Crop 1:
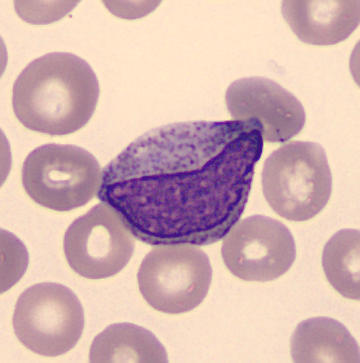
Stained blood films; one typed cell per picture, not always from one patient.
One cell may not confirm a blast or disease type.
Myelocyte.
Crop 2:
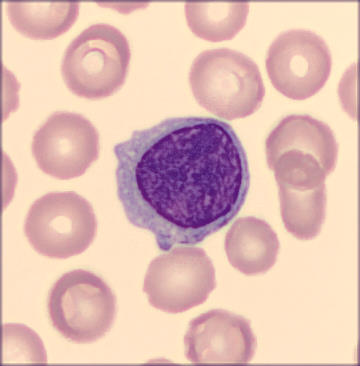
Lymphocyte.
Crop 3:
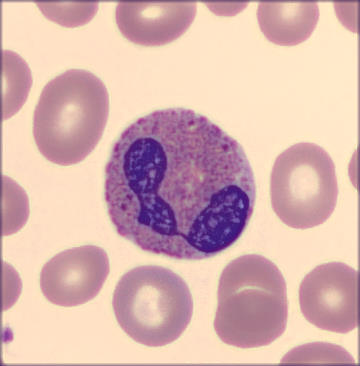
Eosinophil.
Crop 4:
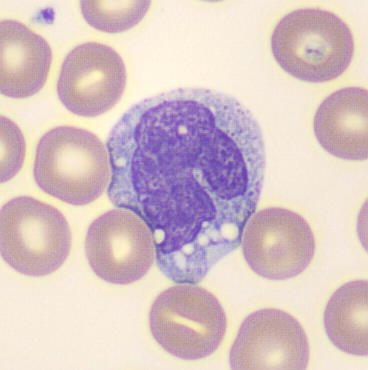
Monocyte.
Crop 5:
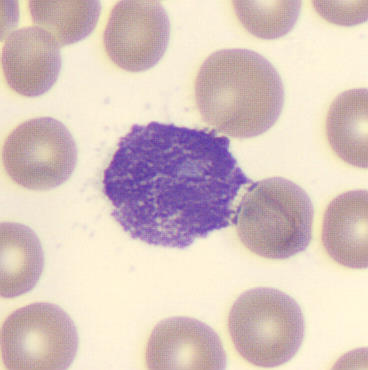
Lysed cell.
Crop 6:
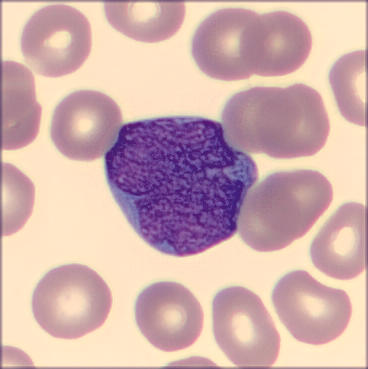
Myeloblast.